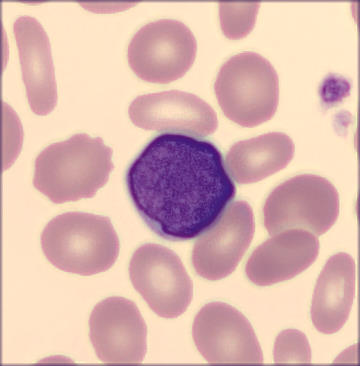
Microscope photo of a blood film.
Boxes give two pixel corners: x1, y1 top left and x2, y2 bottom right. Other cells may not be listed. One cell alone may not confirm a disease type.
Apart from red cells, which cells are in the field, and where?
Lymphoblast: x1=123 y1=132 x2=235 y2=241